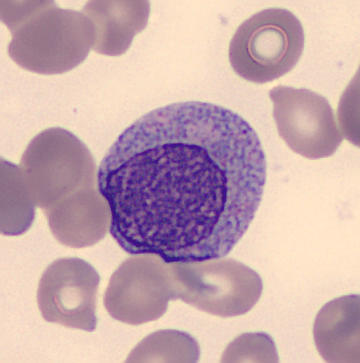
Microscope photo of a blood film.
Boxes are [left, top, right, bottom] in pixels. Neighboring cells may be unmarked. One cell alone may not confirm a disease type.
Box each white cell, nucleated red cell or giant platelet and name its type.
Promyelocyte: [94, 98, 269, 266]